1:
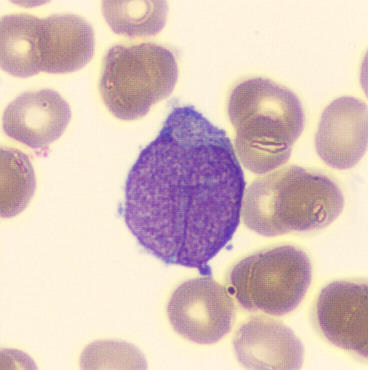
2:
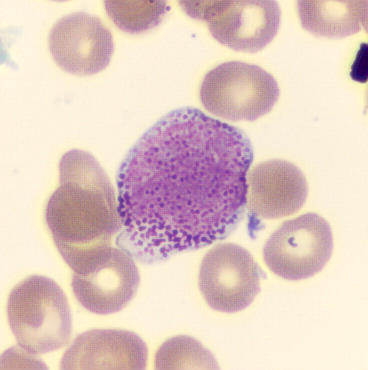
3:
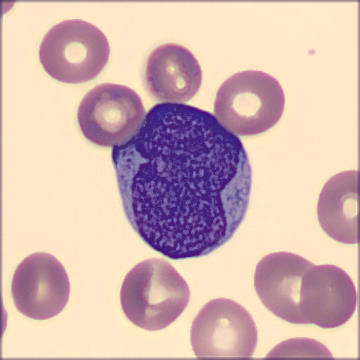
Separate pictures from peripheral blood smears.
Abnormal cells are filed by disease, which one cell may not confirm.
1: acute promyelocytic leukemia (AML-M3) cell
2: acute promyelocytic leukemia (AML-M3) cell
3: acute promyelocytic leukemia (AML-M3) cell